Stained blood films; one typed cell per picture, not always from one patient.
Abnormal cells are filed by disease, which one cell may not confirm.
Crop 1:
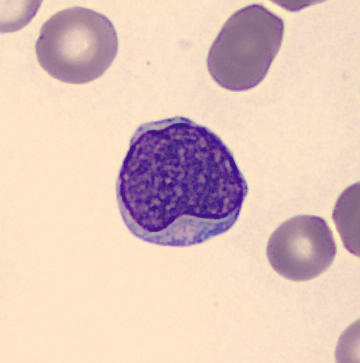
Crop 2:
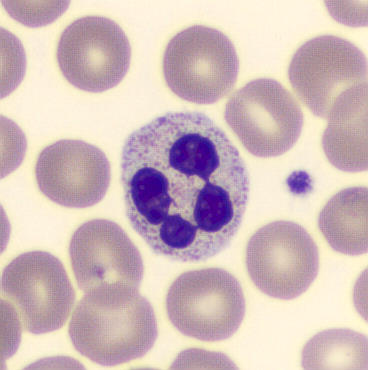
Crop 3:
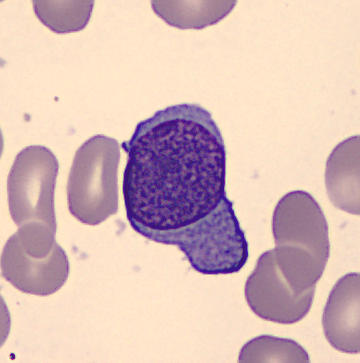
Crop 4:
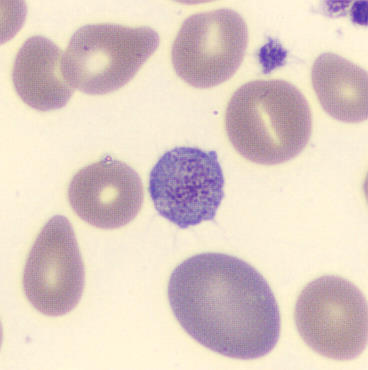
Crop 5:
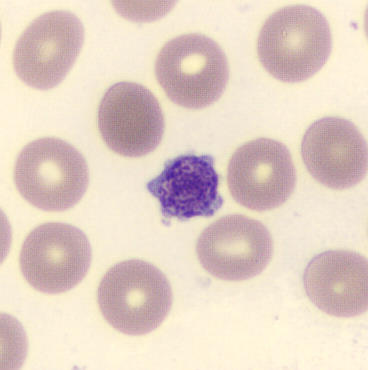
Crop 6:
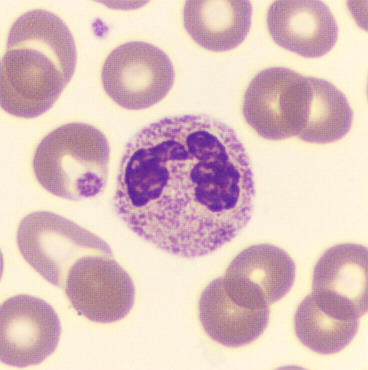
Crop 1: lymphoblast
Crop 2: neutrophil
Crop 3: myeloblast
Crop 4: giant platelet
Crop 5: giant platelet
Crop 6: neutrophil